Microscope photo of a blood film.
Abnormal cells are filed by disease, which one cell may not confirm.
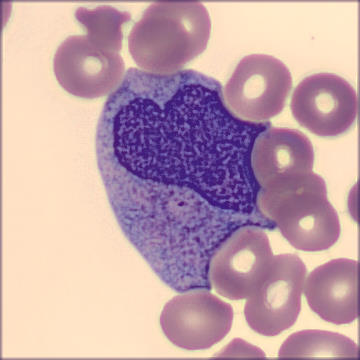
The cell is an acute promyelocytic leukemia (AML-M3) cell.